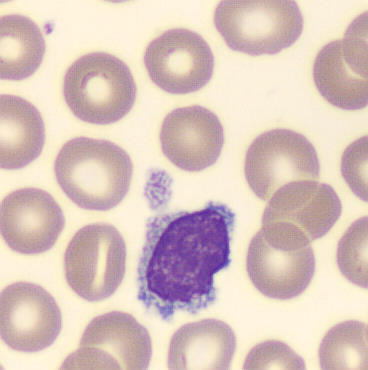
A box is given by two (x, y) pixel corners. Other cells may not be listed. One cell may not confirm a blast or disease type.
Blood smear, cell morphology.
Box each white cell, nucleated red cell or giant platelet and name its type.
Large granular lymphocyte: (133, 199)-(237, 320)